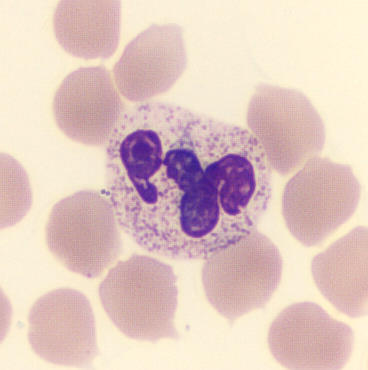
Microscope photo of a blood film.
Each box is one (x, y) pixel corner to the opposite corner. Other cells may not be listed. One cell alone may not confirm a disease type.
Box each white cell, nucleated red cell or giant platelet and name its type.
Neutrophil: (101, 98) to (274, 262)